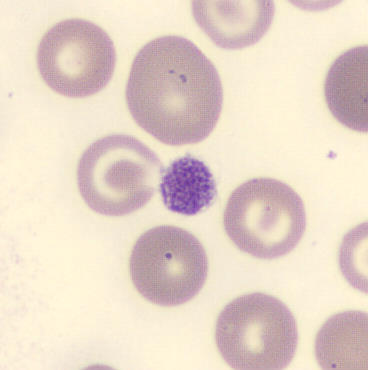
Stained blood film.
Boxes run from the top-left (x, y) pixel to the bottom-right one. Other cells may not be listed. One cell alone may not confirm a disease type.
Giant platelet: (158, 137) to (231, 221)